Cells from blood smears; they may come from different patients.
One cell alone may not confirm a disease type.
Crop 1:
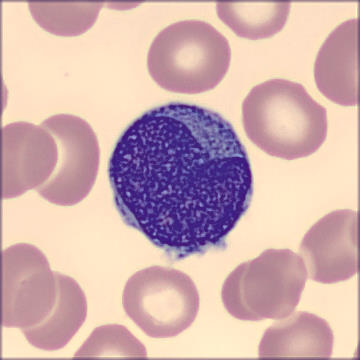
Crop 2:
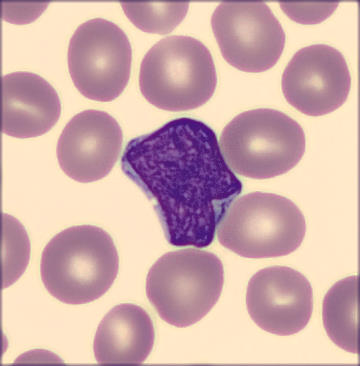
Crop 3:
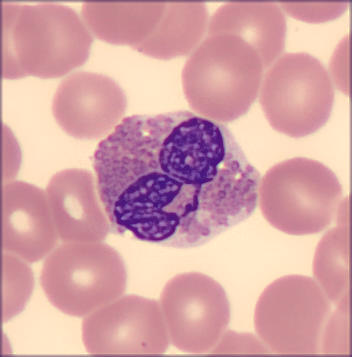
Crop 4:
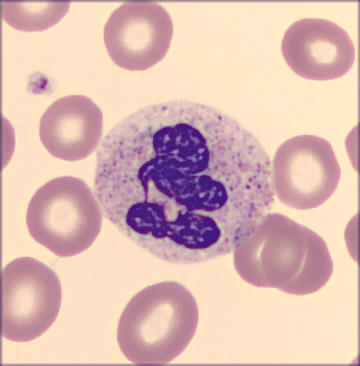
Crop 1: myeloblast
Crop 2: follicular lymphoma cell
Crop 3: eosinophil
Crop 4: neutrophil